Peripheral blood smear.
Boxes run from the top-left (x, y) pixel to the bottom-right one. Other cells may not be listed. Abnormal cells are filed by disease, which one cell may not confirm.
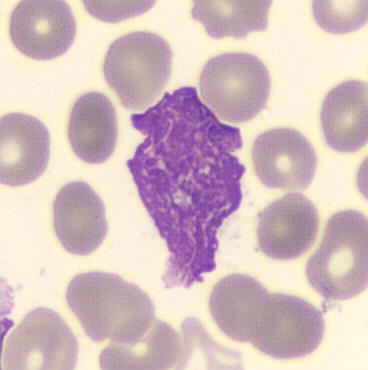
Lysed cell: (125, 85) to (248, 291)